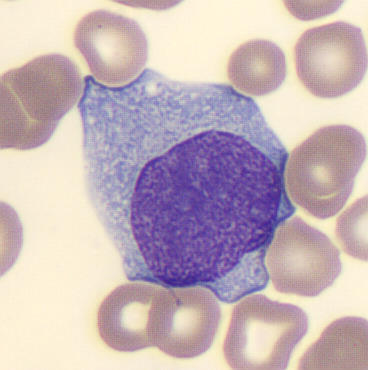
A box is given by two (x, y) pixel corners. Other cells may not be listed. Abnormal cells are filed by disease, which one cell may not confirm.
Stained blood film.
Monoblast: (79, 64)-(298, 301)